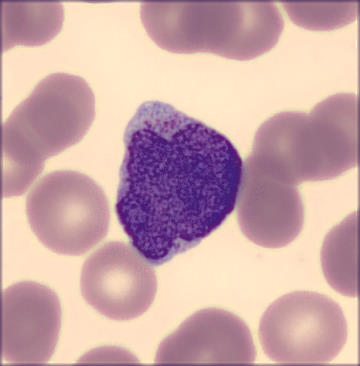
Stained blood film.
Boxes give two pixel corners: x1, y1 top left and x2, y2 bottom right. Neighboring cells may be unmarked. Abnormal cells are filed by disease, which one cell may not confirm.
Acute promyelocytic leukemia (AML-M3) cell: x1=113 y1=98 x2=242 y2=266